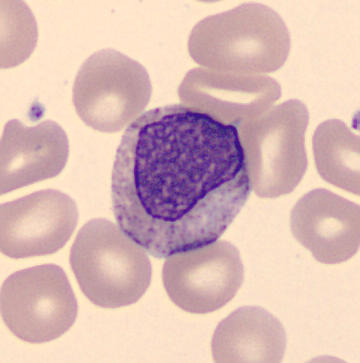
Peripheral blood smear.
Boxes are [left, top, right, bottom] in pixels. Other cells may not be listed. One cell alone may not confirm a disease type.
Myelocyte: [109, 104, 256, 259]